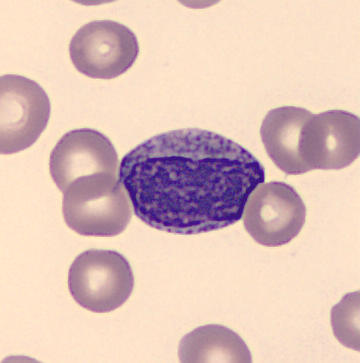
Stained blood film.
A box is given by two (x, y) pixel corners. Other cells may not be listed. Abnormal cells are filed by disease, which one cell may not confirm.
(119, 124)-(262, 237): myelocyte